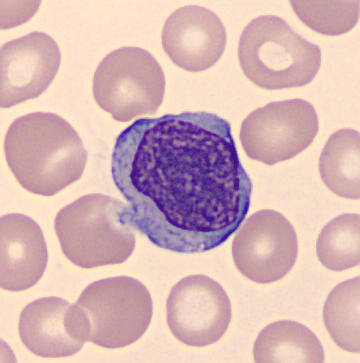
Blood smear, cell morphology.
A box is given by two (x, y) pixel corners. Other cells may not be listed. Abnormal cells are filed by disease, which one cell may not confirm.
(110, 109)-(253, 256): hyperbasophilic/activated lymphocyte